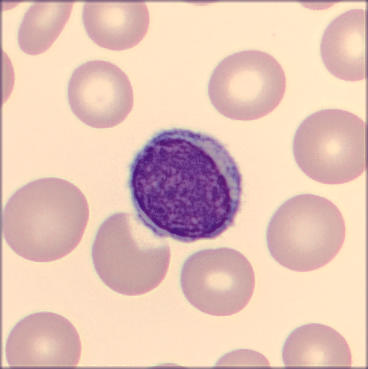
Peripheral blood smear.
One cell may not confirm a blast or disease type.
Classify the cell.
Marginal zone lymphoma cell.